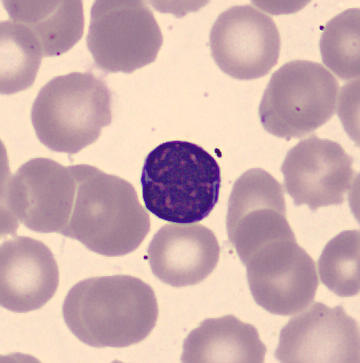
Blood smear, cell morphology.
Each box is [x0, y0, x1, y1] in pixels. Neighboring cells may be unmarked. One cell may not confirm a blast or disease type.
Sézary cell: [136, 138, 222, 222]